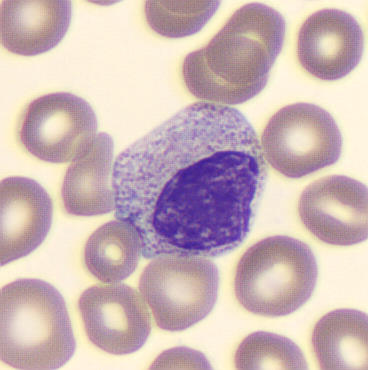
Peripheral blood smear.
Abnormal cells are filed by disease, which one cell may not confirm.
Myelocyte.